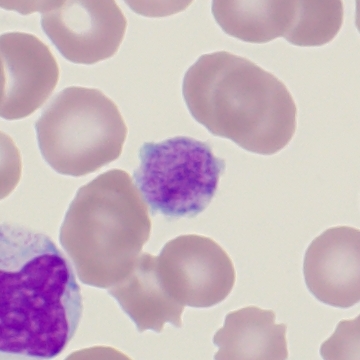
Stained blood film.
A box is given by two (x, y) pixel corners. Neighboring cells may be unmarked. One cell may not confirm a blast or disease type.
Giant platelet: (134, 133)-(224, 217)